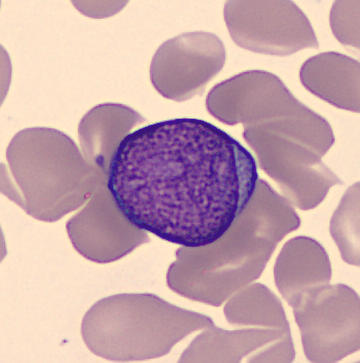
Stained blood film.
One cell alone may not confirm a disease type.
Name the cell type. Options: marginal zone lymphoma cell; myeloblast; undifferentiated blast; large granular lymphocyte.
Myeloblast.